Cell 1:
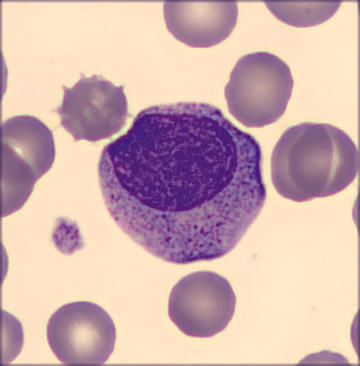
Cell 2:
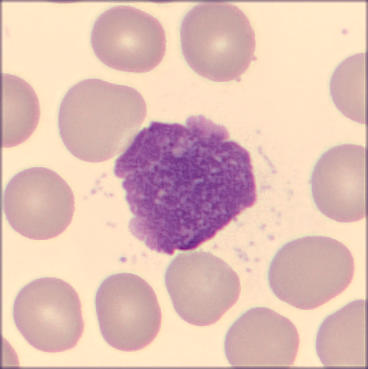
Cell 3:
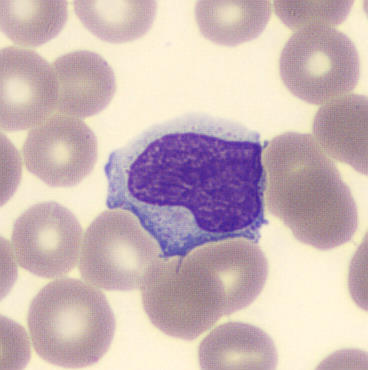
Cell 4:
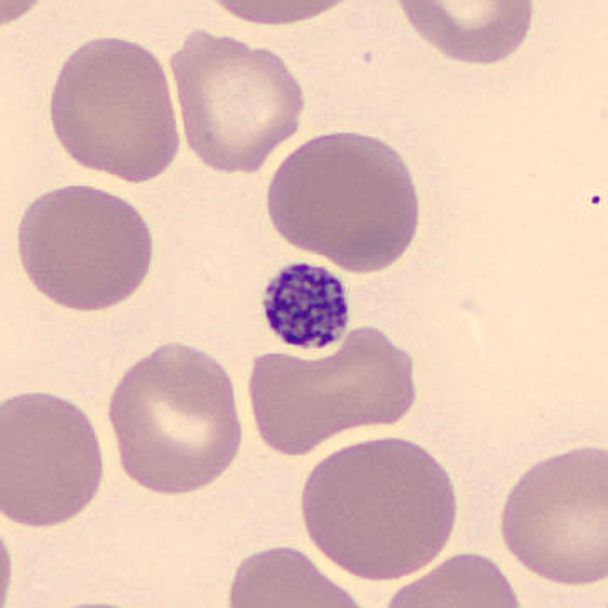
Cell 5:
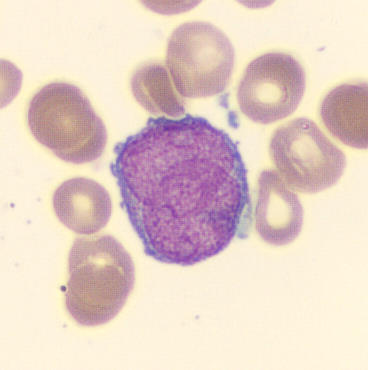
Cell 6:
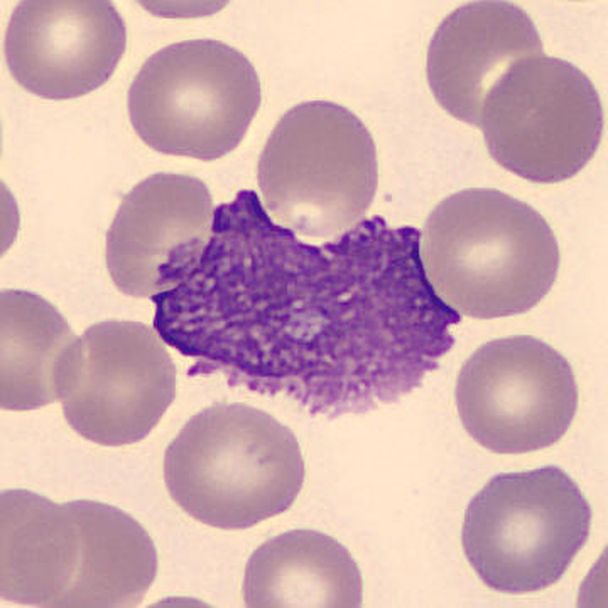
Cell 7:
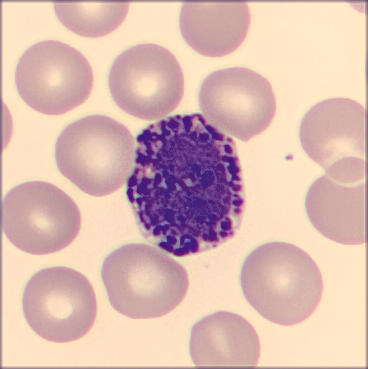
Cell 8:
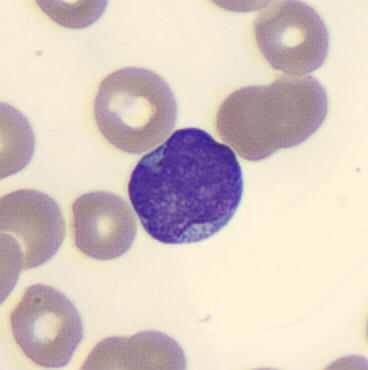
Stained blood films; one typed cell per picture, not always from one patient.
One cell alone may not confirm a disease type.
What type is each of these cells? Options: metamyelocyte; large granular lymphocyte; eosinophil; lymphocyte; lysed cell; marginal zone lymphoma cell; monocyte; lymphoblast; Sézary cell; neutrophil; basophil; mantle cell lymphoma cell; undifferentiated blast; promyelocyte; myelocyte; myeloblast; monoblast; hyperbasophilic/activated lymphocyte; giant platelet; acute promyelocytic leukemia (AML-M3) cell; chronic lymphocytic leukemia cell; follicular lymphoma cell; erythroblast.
Cell 1: myelocyte
Cell 2: lysed cell
Cell 3: hyperbasophilic/activated lymphocyte
Cell 4: giant platelet
Cell 5: acute promyelocytic leukemia (AML-M3) cell
Cell 6: lysed cell
Cell 7: basophil
Cell 8: undifferentiated blast